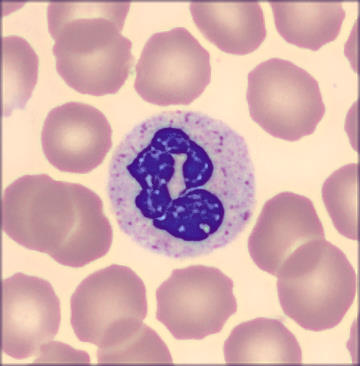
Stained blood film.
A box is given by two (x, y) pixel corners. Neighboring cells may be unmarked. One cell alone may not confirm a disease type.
(106, 107)-(257, 260): neutrophil